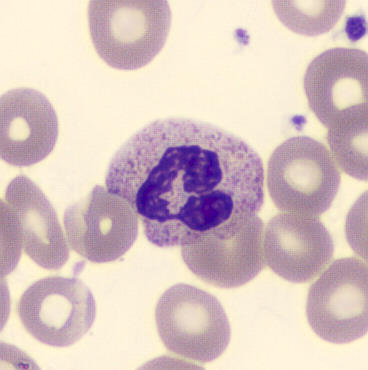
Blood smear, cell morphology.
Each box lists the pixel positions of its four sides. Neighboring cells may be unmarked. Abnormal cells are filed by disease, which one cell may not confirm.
Neutrophil: left=105, top=114, right=265, bottom=249